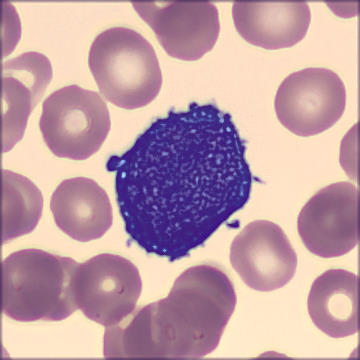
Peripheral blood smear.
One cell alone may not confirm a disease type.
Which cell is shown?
Lymphoblast.